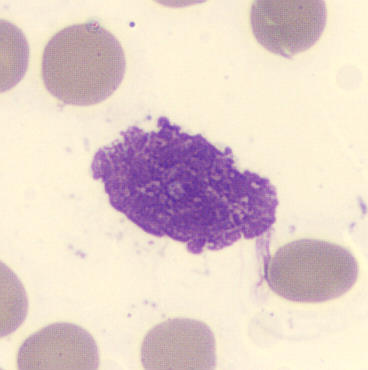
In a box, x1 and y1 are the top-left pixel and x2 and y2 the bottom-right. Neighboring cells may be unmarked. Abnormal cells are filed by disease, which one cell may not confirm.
Stained blood film.
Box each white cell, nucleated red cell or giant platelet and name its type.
Lysed cell: x1=89 y1=113 x2=273 y2=256